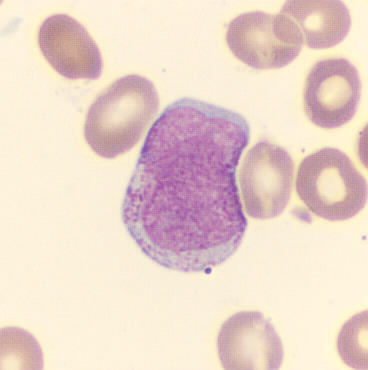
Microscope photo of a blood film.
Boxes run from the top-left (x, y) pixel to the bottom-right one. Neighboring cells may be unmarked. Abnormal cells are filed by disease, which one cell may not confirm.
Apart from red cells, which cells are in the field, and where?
Acute promyelocytic leukemia (AML-M3) cell: (120, 99) to (255, 274)